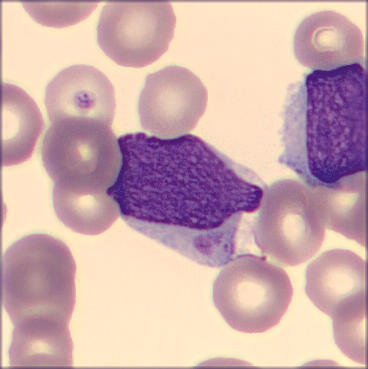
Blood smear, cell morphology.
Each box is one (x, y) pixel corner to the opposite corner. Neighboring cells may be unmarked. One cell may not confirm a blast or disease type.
(102, 127) to (263, 268): myeloblast